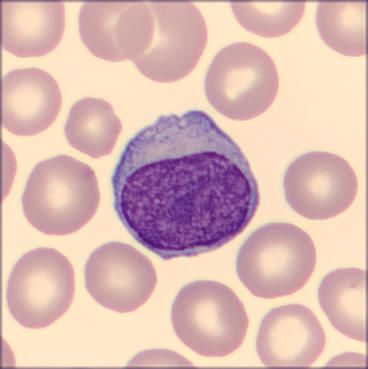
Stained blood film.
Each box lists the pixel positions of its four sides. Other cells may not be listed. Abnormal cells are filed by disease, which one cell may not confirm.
Hyperbasophilic/activated lymphocyte: left=110, top=107, right=260, bottom=259